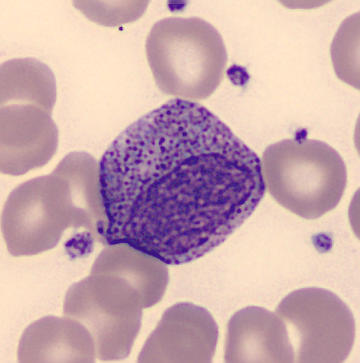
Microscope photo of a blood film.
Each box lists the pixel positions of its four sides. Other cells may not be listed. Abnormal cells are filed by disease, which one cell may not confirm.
left=93, top=99, right=265, bottom=266: promyelocyte